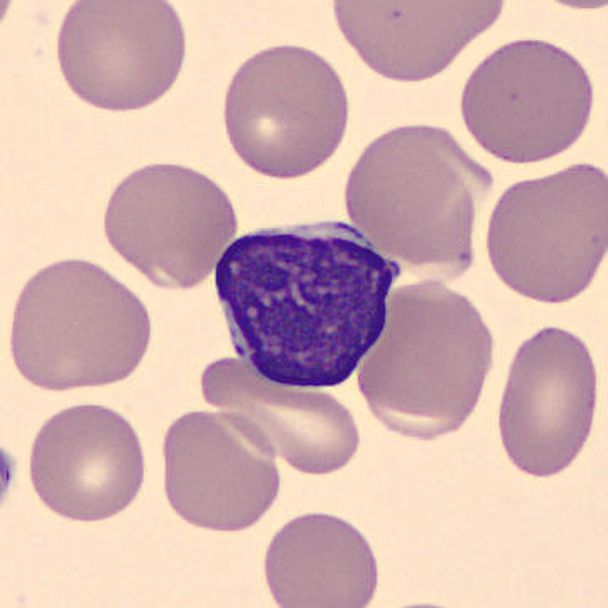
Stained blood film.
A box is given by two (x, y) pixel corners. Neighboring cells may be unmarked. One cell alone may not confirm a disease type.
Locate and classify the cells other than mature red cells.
Chronic lymphocytic leukemia cell: (213, 218)-(399, 390)